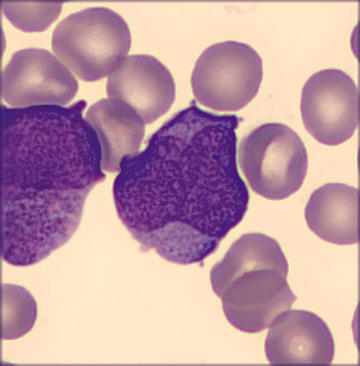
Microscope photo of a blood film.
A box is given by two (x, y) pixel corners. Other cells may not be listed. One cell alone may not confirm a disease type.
Acute promyelocytic leukemia (AML-M3) cell: (0, 104)-(105, 268)
Acute promyelocytic leukemia (AML-M3) cell: (111, 104)-(251, 265)